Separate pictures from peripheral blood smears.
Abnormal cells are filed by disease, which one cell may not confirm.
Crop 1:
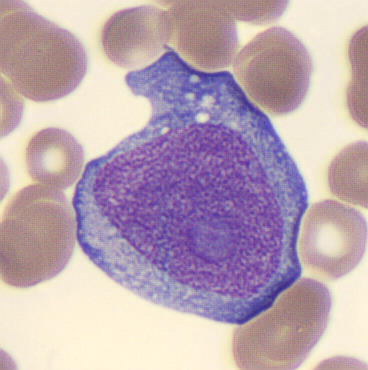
Monoblast.
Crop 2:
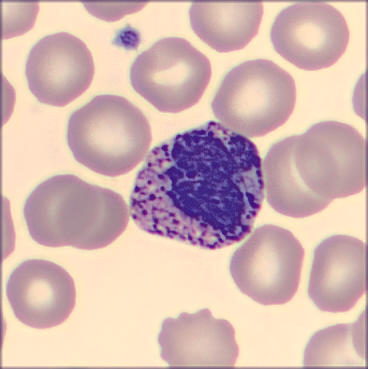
Basophil.
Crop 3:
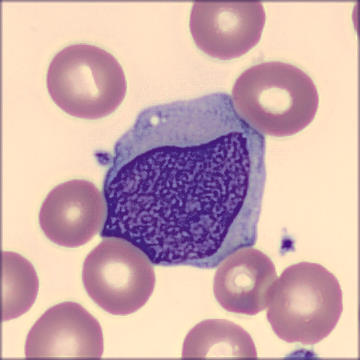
Myeloblast.